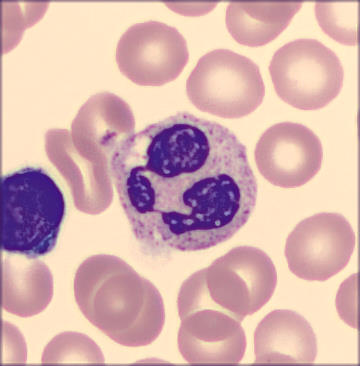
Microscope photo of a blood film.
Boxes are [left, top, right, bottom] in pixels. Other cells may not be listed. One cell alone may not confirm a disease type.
Neutrophil: [113, 110, 256, 259]